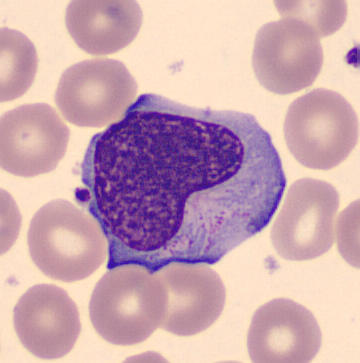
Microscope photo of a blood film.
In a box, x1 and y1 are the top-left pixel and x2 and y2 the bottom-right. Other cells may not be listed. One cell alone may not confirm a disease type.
Hyperbasophilic/activated lymphocyte: x1=78 y1=92 x2=283 y2=273